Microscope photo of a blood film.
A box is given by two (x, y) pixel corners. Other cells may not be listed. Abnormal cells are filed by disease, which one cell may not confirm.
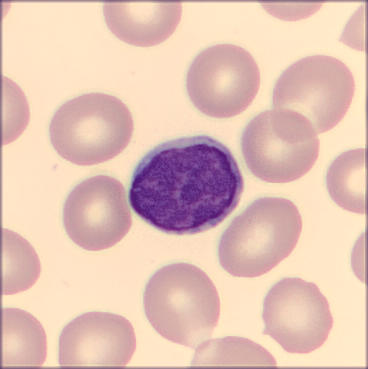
Lymphocyte: (127, 133)-(242, 236)